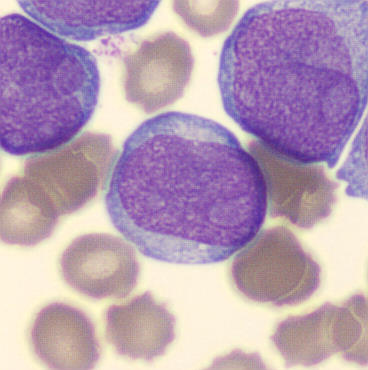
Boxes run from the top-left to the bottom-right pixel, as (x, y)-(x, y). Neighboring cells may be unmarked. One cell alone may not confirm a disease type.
Peripheral blood smear.
3 cells are marked: monoblast (3).
Monoblast: (1, 29)-(91, 143)
Monoblast: (102, 109)-(268, 267)
Monoblast: (215, 12)-(363, 203)